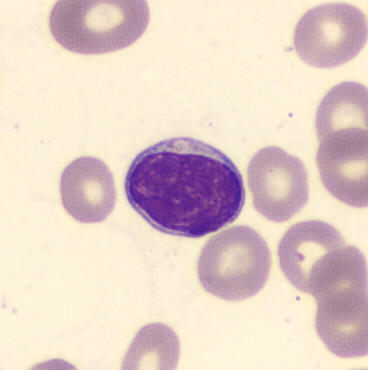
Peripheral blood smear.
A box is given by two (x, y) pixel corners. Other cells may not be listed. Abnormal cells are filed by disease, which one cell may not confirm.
Lymphocyte: (123, 134)-(246, 240)